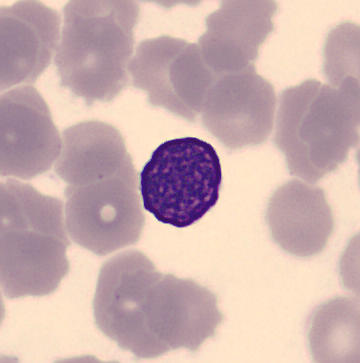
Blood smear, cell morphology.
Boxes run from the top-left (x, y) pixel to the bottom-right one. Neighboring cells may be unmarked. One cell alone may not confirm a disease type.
Follicular lymphoma cell: (136, 133) to (225, 228)